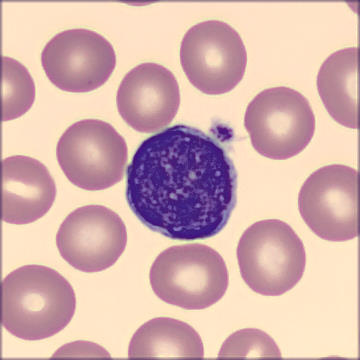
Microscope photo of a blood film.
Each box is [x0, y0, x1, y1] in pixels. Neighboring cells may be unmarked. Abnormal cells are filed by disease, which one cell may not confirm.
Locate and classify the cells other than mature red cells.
Chronic lymphocytic leukemia cell: [125, 121, 239, 242]